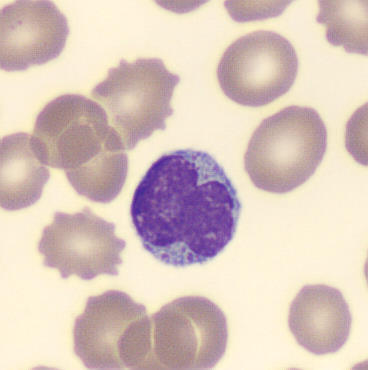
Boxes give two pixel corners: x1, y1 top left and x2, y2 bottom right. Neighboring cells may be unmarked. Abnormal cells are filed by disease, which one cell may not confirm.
Peripheral blood smear.
Large granular lymphocyte: x1=128 y1=144 x2=243 y2=270